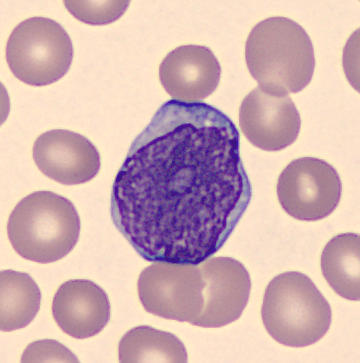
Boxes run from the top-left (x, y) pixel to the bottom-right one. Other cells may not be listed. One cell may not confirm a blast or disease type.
Peripheral blood smear.
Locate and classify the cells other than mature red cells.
Lymphoblast: (109, 99) to (253, 266)